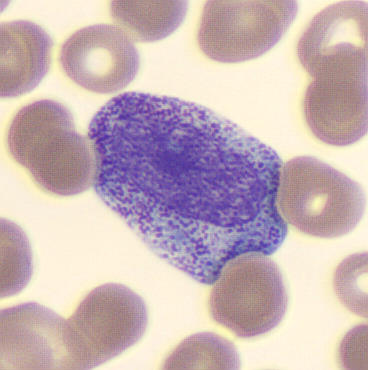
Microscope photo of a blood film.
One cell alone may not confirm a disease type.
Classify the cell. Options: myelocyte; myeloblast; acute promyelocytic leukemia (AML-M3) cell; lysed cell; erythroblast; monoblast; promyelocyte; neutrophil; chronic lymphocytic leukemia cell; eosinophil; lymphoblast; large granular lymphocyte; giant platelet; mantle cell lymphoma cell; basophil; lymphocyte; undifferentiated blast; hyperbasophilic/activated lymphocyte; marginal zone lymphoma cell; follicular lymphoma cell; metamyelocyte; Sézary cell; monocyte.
Promyelocyte.